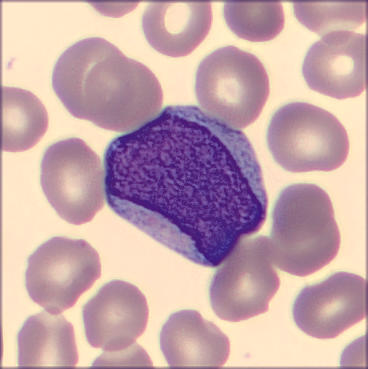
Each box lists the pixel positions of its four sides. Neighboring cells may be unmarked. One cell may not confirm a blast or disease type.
Peripheral blood smear.
Myeloblast: left=99, top=104, right=268, bottom=267